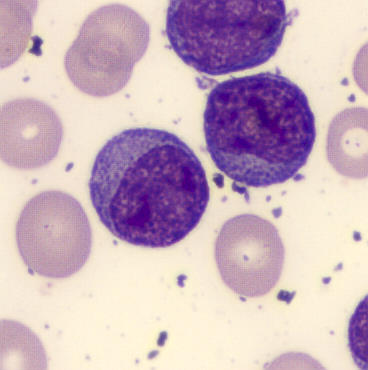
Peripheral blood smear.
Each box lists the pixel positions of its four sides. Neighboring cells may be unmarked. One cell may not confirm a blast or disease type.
Lymphoblast: left=86, top=124, right=211, bottom=250
Lymphoblast: left=163, top=0, right=295, bottom=79
Lymphoblast: left=201, top=70, right=318, bottom=187
3 cells are marked: lymphoblast (3).